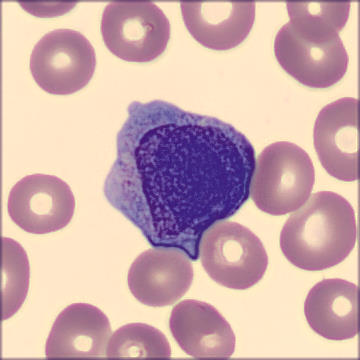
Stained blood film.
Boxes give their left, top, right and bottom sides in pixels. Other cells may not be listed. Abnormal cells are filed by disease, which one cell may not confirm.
Acute promyelocytic leukemia (AML-M3) cell: left=103, top=96, right=255, bottom=260